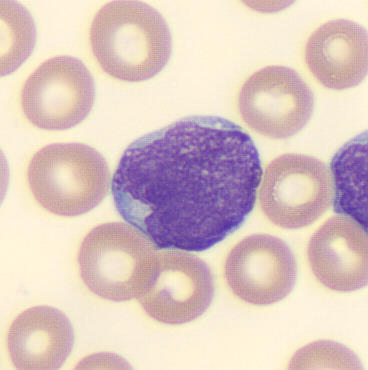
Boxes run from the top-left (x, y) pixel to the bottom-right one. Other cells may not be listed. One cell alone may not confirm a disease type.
Microscope photo of a blood film.
Lymphoblast: (109, 107) to (266, 254)